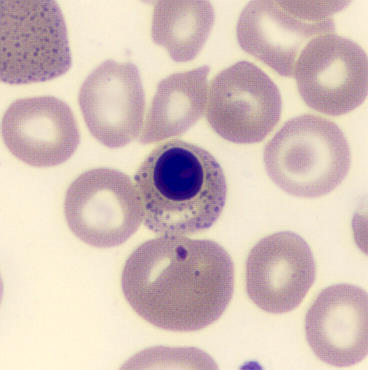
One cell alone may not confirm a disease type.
Blood smear, cell morphology.
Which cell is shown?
This is an erythroblast.